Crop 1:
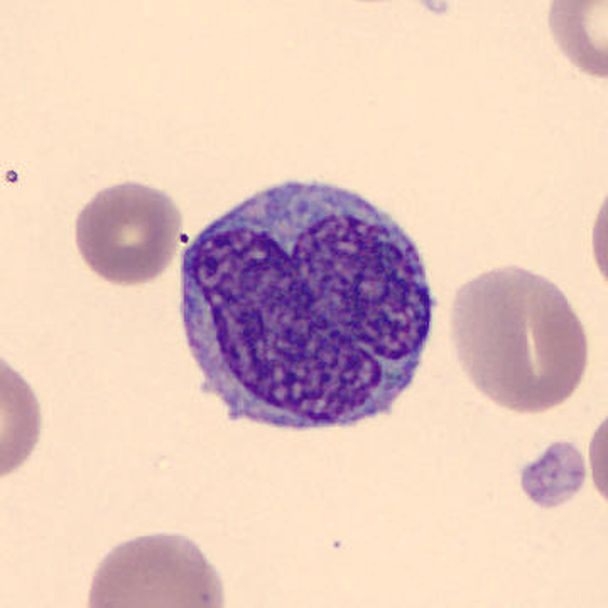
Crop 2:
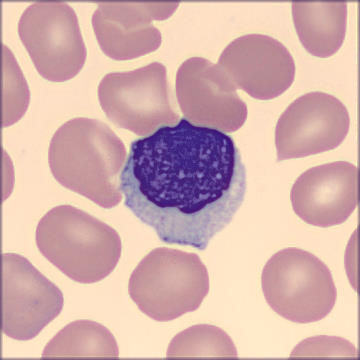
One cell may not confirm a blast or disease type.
Stained blood films; one typed cell per picture, not always from one patient.
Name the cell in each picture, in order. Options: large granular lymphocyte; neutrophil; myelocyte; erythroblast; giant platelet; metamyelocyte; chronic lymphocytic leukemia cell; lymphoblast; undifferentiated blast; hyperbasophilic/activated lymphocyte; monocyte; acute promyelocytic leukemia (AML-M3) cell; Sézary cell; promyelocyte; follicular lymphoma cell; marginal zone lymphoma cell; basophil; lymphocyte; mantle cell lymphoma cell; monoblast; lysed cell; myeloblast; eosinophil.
Crop 1: monoblast
Crop 2: large granular lymphocyte